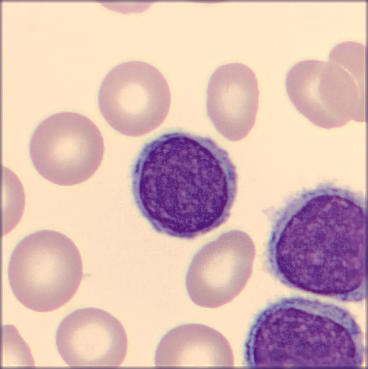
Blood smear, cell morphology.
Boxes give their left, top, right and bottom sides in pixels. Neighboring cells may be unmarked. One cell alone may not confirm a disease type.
Marginal zone lymphoma cell: left=128, top=129, right=240, bottom=240
Marginal zone lymphoma cell: left=260, top=179, right=368, bottom=297